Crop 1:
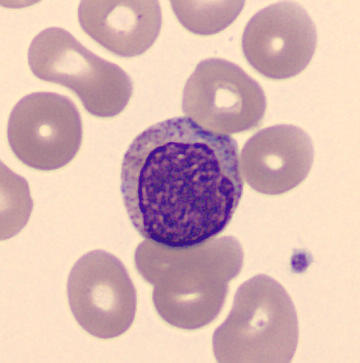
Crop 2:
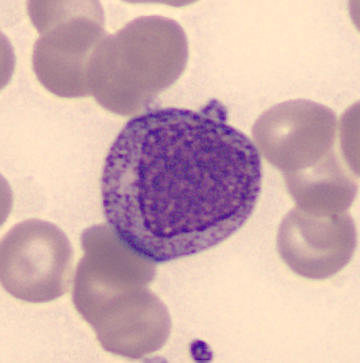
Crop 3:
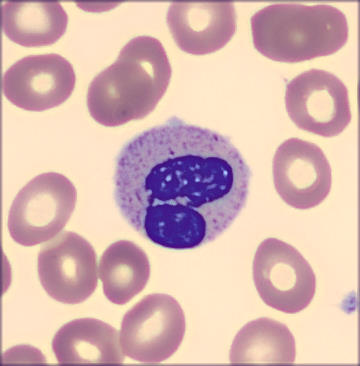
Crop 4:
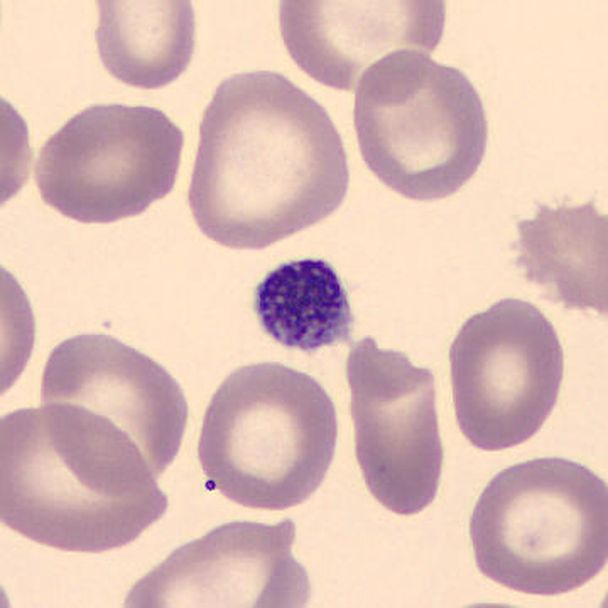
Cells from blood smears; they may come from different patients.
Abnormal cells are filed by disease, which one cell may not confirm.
Crop 1: myelocyte
Crop 2: myelocyte
Crop 3: neutrophil
Crop 4: giant platelet